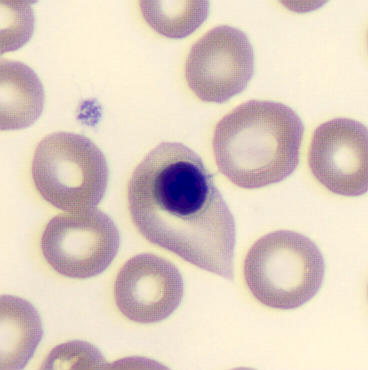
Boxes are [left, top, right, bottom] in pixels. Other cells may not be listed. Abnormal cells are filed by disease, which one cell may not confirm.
Blood smear, cell morphology.
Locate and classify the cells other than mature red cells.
Erythroblast: [127, 139, 236, 280]